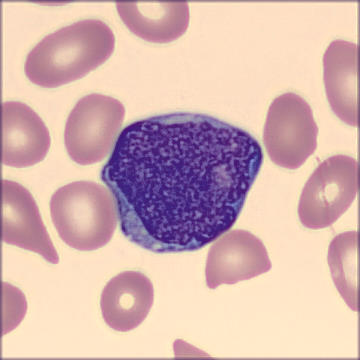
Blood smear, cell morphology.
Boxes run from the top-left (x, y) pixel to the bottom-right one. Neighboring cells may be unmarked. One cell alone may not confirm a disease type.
Undifferentiated blast: (101, 109) to (264, 254)